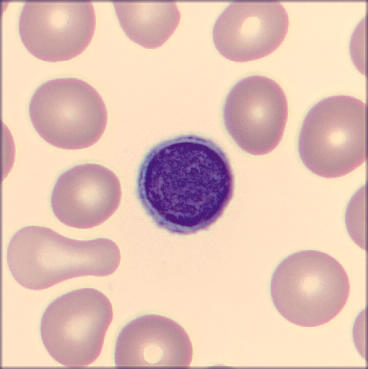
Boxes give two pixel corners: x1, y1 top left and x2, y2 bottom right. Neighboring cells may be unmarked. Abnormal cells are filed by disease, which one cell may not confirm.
Blood smear, cell morphology.
Lymphocyte: x1=134 y1=132 x2=234 y2=236